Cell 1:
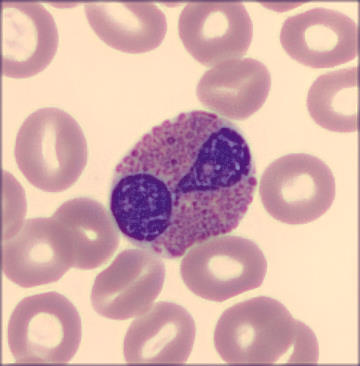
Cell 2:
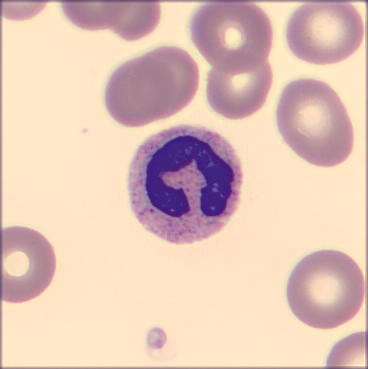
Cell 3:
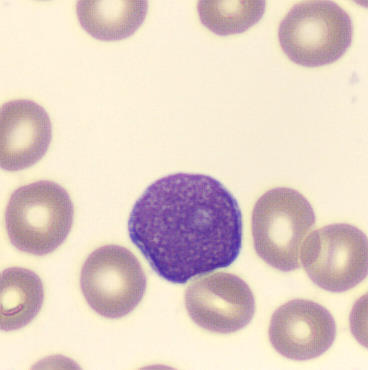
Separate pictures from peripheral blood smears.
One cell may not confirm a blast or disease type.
Cell 1: eosinophil
Cell 2: neutrophil
Cell 3: undifferentiated blast